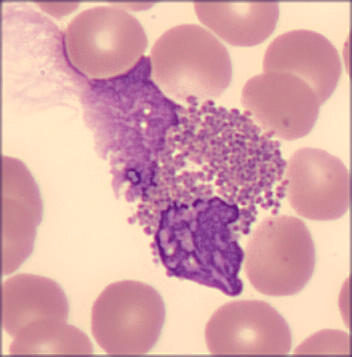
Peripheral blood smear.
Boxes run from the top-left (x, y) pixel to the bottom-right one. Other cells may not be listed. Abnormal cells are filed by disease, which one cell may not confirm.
Eosinophil: (85, 58) to (284, 298)